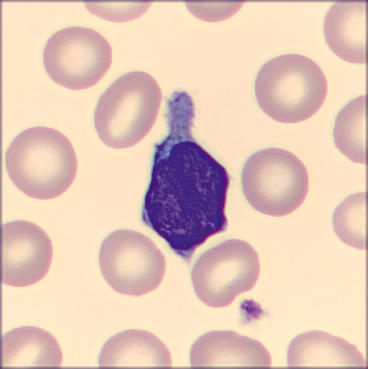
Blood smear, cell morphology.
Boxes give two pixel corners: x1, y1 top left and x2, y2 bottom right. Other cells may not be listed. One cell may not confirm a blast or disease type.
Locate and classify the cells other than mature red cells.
Sézary cell: x1=139 y1=103 x2=230 y2=262